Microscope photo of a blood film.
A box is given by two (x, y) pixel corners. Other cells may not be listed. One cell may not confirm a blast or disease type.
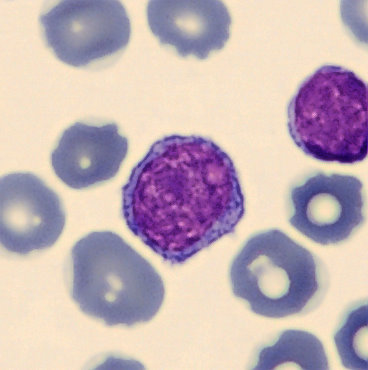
Chronic lymphocytic leukemia cell: (69, 350)-(162, 369)
Chronic lymphocytic leukemia cell: (119, 131)-(247, 266)
Chronic lymphocytic leukemia cell: (282, 62)-(367, 165)
3 cells are marked: chronic lymphocytic leukemia cell (3).